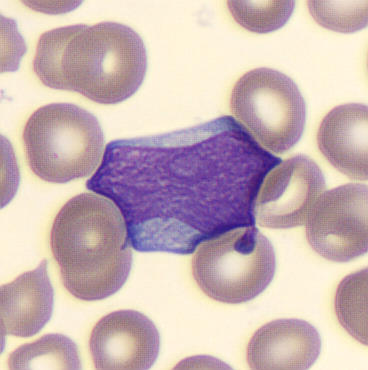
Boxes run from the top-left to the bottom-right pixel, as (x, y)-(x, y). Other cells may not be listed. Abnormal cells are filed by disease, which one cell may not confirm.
Stained blood film.
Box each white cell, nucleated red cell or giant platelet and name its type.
Myeloblast: (88, 113)-(282, 260)